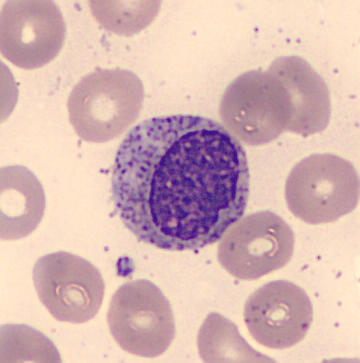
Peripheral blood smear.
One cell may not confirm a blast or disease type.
The cell is a myelocyte.